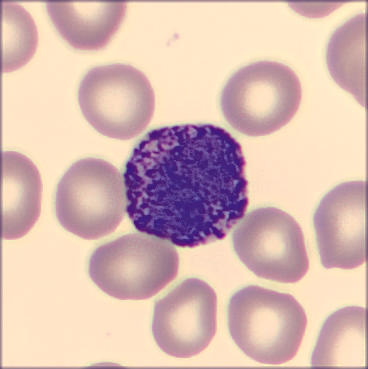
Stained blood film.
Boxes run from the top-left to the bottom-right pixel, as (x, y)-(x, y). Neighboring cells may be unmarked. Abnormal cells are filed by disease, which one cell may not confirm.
Basophil: (122, 120)-(250, 249)